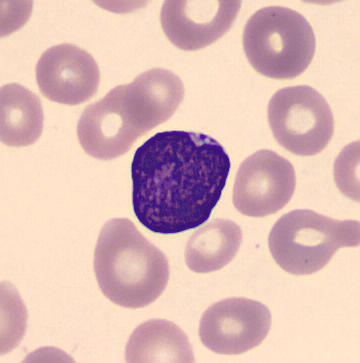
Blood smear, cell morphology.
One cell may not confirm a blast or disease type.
The cell is a lymphoblast.